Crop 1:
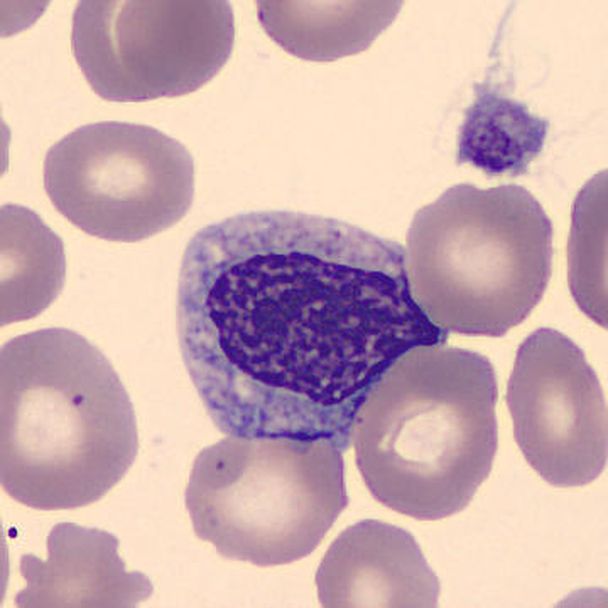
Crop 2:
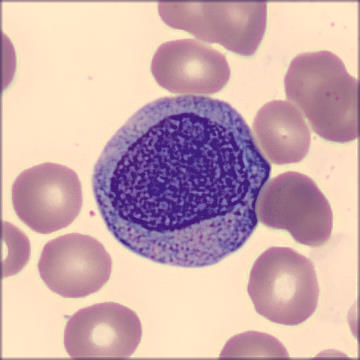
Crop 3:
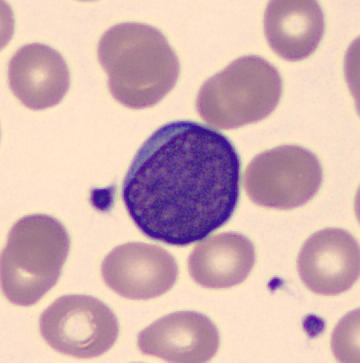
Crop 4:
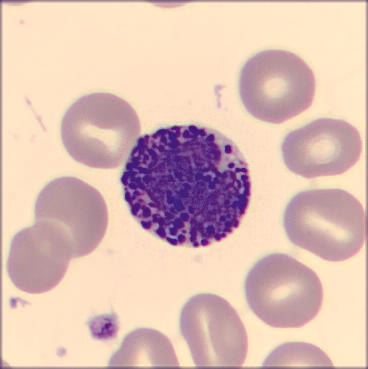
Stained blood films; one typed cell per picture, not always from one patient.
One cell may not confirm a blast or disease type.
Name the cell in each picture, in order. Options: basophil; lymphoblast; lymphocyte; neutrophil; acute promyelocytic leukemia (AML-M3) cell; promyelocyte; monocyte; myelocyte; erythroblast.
Crop 1: myelocyte
Crop 2: acute promyelocytic leukemia (AML-M3) cell
Crop 3: lymphocyte
Crop 4: basophil